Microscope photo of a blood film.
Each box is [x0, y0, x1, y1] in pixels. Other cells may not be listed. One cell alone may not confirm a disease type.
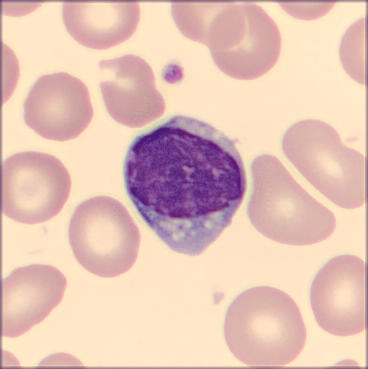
Lymphocyte: [121, 114, 248, 257]